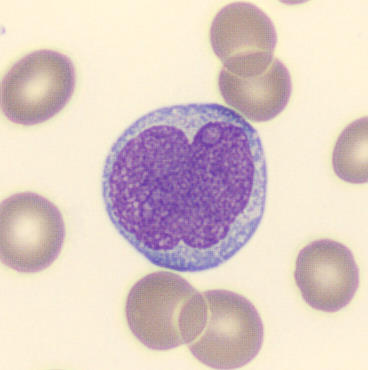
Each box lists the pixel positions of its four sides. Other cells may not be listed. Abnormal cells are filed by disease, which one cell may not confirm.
Microscope photo of a blood film.
Monoblast: left=97, top=98, right=273, bottom=275